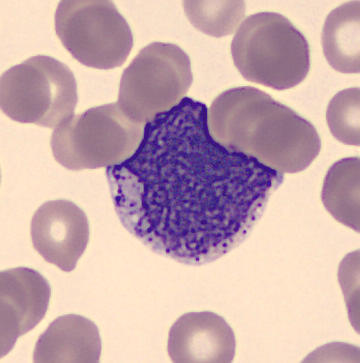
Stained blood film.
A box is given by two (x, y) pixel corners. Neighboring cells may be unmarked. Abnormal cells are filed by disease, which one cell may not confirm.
Myelocyte: (105, 97)-(281, 269)